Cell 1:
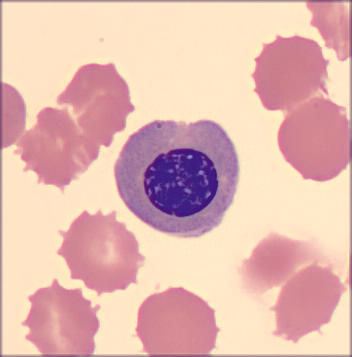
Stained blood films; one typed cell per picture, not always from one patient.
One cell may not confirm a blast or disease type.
Erythroblast.
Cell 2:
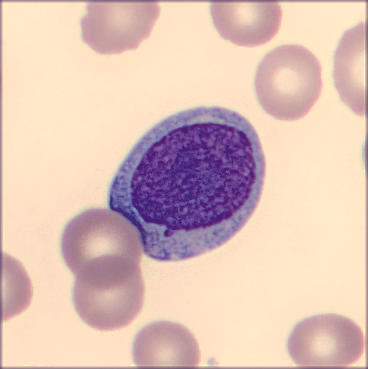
Myeloblast.
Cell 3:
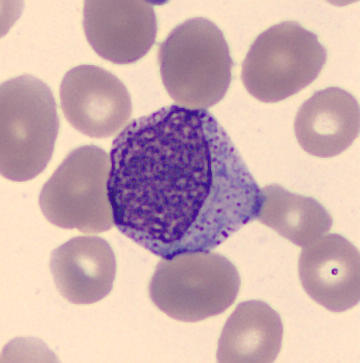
Promyelocyte.
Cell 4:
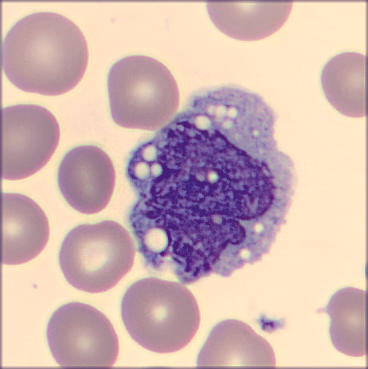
Monocyte.
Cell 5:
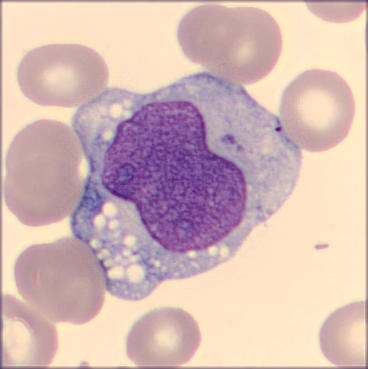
Monoblast.
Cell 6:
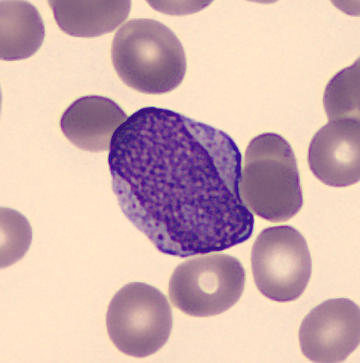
Acute promyelocytic leukemia (AML-M3) cell.